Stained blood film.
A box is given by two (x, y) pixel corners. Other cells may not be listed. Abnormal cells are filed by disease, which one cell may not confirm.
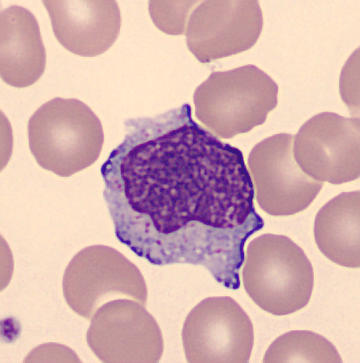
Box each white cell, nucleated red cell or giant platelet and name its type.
Hyperbasophilic/activated lymphocyte: (97, 101)-(259, 279)